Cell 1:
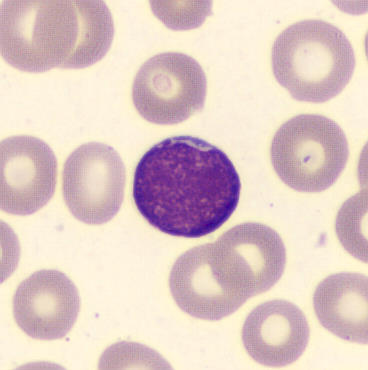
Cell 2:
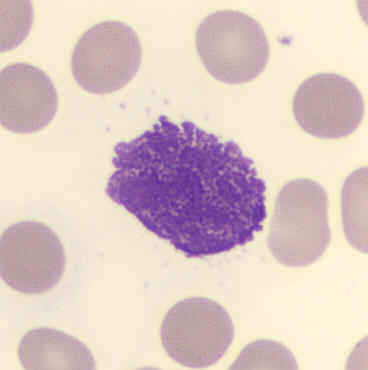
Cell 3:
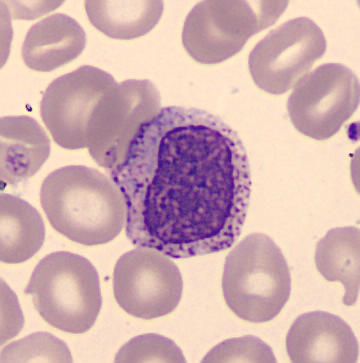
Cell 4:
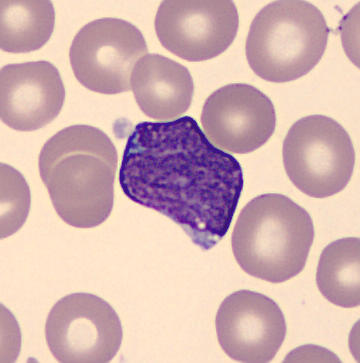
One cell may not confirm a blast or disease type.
Cells from blood smears; they may come from different patients.
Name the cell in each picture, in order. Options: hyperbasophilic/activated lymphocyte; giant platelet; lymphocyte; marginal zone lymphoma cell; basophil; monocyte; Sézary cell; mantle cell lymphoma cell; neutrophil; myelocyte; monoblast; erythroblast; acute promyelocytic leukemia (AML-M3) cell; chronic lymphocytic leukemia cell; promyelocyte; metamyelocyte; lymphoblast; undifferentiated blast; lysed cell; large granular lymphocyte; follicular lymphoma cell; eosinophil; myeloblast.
Cell 1: mantle cell lymphoma cell
Cell 2: lysed cell
Cell 3: myelocyte
Cell 4: lymphoblast